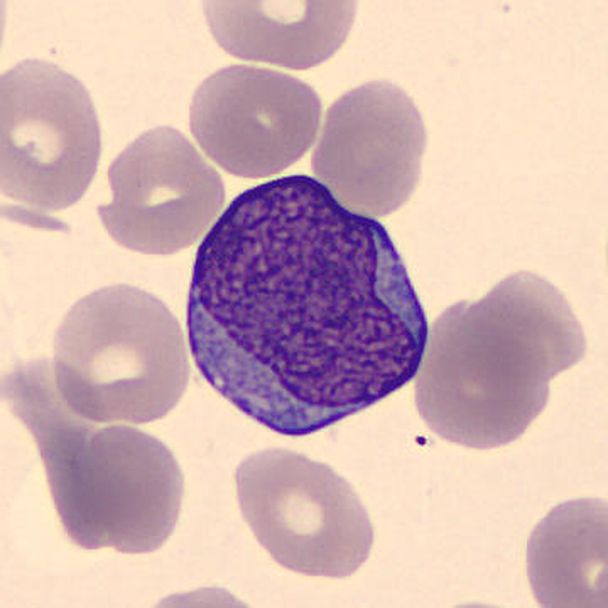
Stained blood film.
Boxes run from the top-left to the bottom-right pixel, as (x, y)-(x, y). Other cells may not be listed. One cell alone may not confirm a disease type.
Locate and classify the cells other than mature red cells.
Myeloblast: (186, 175)-(428, 438)